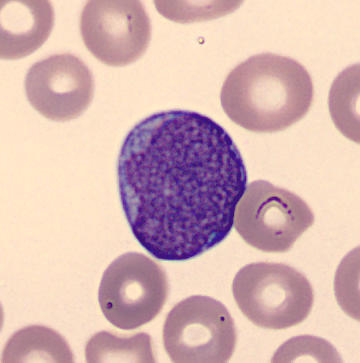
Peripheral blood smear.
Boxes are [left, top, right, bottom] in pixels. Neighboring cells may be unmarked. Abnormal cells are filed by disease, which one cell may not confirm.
[113, 107, 249, 261]: monoblast